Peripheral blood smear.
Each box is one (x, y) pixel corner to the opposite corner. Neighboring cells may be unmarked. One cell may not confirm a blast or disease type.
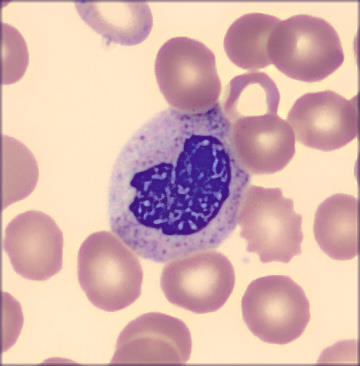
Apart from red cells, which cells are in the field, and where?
Metamyelocyte: (103, 104) to (248, 264)